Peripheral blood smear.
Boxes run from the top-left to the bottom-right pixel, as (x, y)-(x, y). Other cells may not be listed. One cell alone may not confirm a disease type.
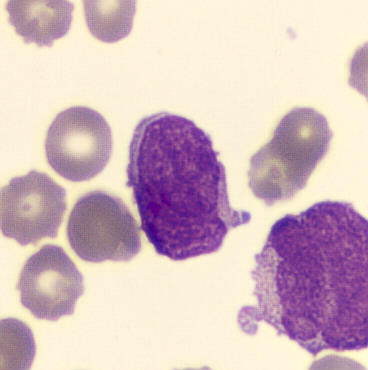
Acute promyelocytic leukemia (AML-M3) cell: (125, 109)-(236, 261)
Acute promyelocytic leukemia (AML-M3) cell: (238, 173)-(368, 337)